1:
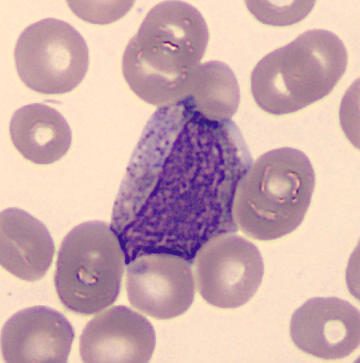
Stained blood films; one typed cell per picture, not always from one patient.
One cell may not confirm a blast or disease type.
Myelocyte.
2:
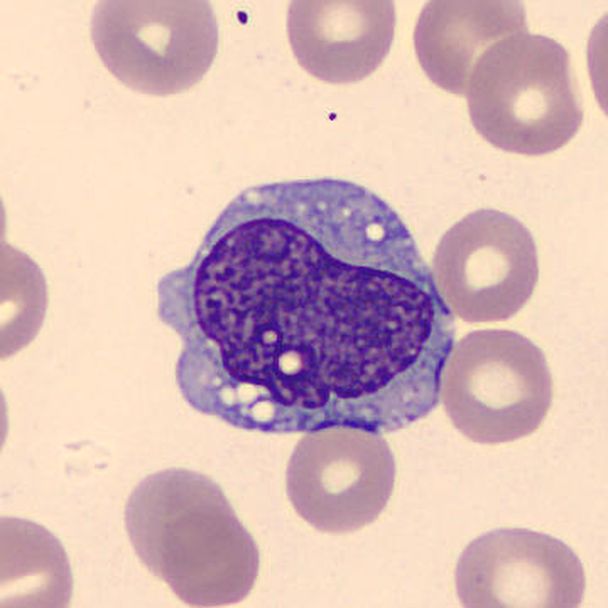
Monoblast.
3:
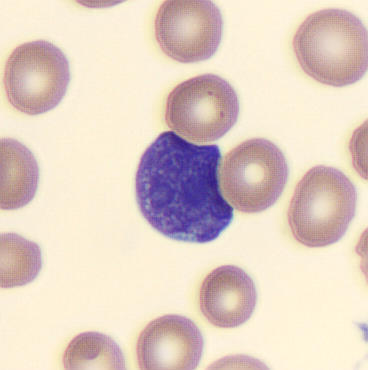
Lymphoblast.